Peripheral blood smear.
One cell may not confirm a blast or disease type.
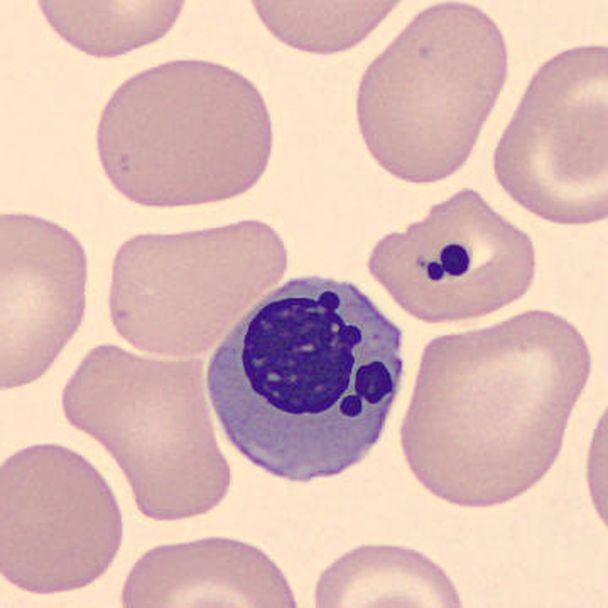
Erythroblast.